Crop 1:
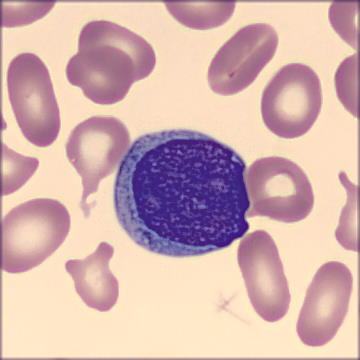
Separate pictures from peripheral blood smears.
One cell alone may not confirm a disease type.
Undifferentiated blast.
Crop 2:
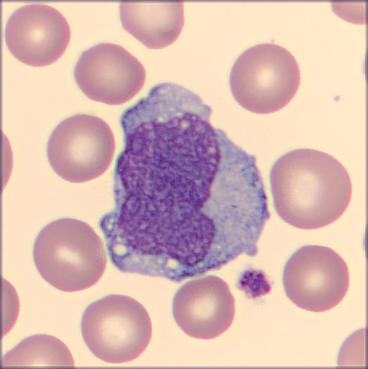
Monocyte.